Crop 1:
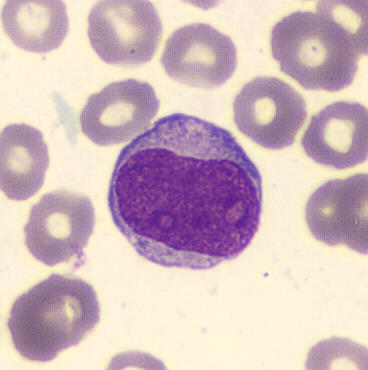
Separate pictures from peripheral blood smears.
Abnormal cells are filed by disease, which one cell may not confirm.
Monoblast.
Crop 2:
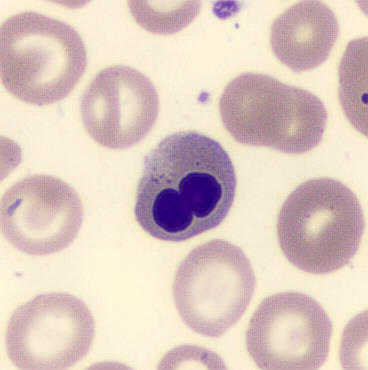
Erythroblast.
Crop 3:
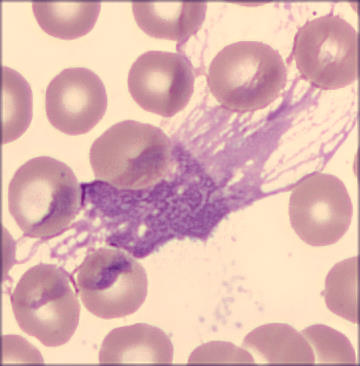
Lysed cell.
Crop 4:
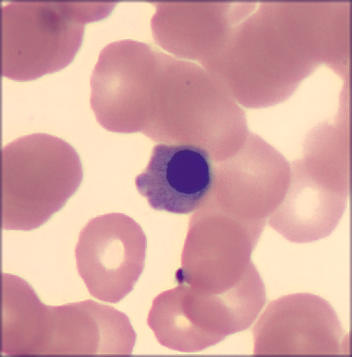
Erythroblast.
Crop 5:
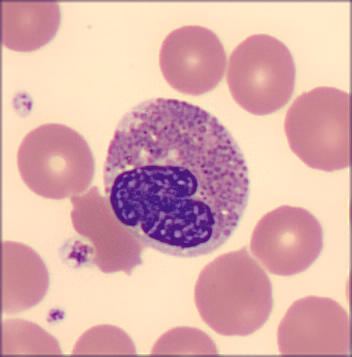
Eosinophil.
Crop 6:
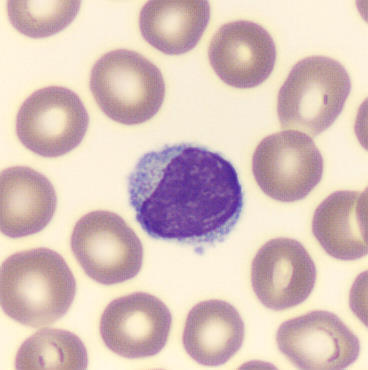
Large granular lymphocyte.